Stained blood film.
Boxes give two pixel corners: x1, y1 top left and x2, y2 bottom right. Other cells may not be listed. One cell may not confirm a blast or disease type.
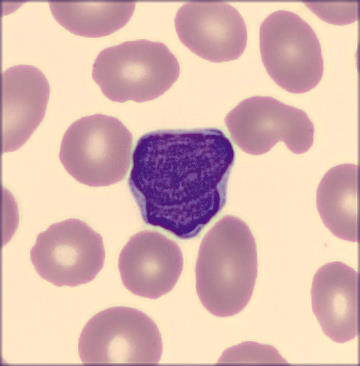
x1=127 y1=123 x2=235 y2=238: follicular lymphoma cell